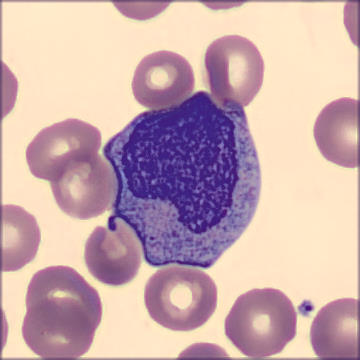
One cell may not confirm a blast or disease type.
Peripheral blood smear.
Classified as an acute promyelocytic leukemia (AML-M3) cell.